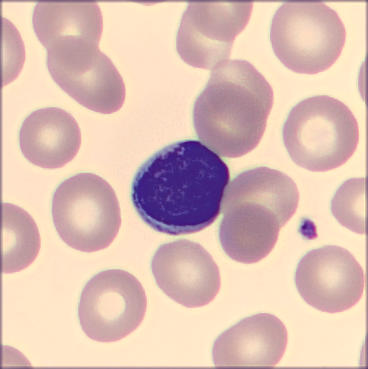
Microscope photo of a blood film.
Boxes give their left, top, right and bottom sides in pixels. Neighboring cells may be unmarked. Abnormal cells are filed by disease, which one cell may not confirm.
Chronic lymphocytic leukemia cell: left=127, top=137, right=229, bottom=236